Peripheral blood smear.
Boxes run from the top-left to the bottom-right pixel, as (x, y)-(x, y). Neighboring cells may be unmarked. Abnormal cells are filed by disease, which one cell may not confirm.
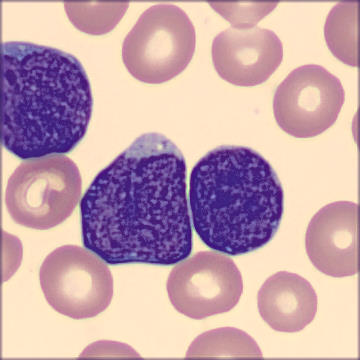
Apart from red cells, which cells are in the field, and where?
Undifferentiated blast: (1, 41)-(94, 162)
Undifferentiated blast: (79, 132)-(195, 268)
Undifferentiated blast: (187, 142)-(286, 256)
3 cells are marked: undifferentiated blast (3).